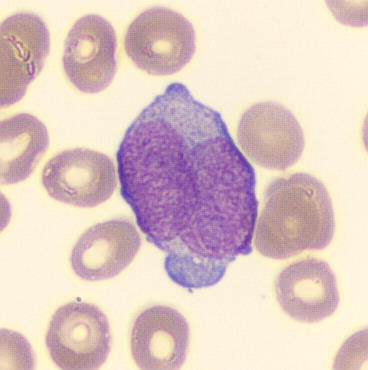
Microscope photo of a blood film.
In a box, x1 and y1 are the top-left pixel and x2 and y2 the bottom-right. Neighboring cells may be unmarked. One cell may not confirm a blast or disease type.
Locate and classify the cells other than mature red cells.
Acute promyelocytic leukemia (AML-M3) cell: x1=111 y1=79 x2=259 y2=296